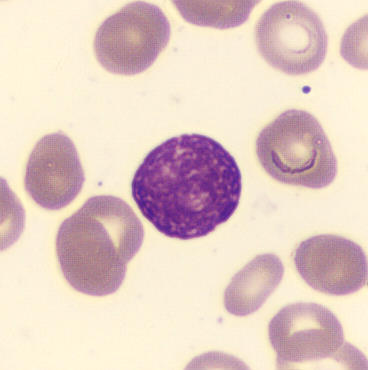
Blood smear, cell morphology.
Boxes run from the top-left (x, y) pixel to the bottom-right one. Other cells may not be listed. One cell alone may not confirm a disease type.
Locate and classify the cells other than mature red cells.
Lymphoblast: (129, 130) to (245, 242)